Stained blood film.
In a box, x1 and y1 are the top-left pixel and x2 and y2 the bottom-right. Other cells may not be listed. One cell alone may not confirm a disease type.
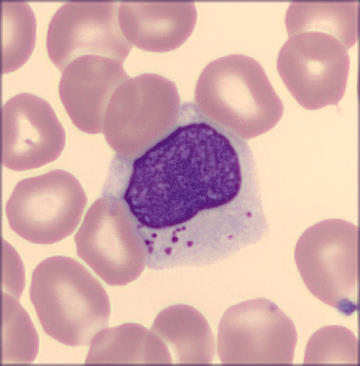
x1=115 y1=102 x2=266 y2=270: large granular lymphocyte